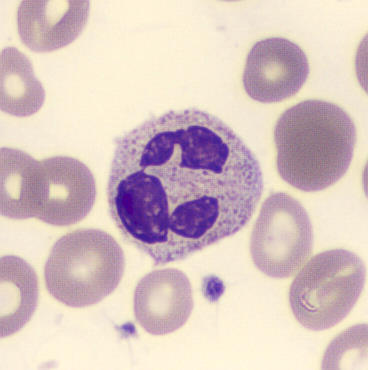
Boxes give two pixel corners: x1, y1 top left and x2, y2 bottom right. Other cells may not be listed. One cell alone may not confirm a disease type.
Microscope photo of a blood film.
Neutrophil: x1=107 y1=104 x2=264 y2=262